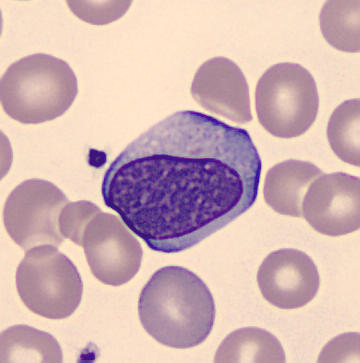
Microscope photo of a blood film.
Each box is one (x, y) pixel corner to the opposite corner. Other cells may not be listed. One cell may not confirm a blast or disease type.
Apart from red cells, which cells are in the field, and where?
Hyperbasophilic/activated lymphocyte: (102, 107) to (262, 253)